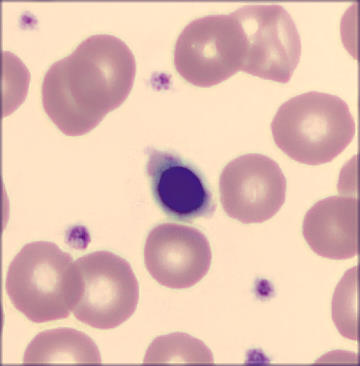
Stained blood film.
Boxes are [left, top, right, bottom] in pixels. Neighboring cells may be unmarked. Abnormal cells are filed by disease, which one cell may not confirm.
Erythroblast: [144, 149, 213, 220]